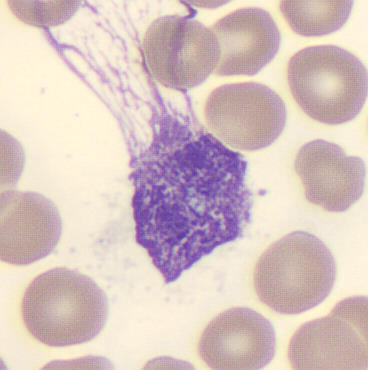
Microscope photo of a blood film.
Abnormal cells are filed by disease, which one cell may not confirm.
Classified as a lysed cell.